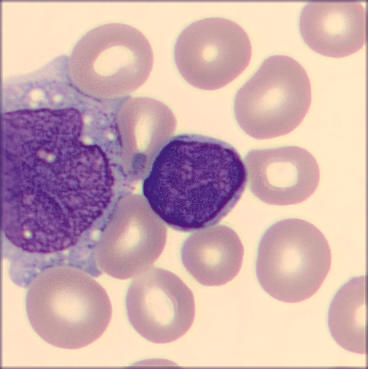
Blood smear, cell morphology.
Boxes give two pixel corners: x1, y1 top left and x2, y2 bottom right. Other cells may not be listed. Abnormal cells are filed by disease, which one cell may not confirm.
Monocyte: x1=0 y1=101 x2=139 y2=260
Chronic lymphocytic leukemia cell: x1=144 y1=132 x2=244 y2=229